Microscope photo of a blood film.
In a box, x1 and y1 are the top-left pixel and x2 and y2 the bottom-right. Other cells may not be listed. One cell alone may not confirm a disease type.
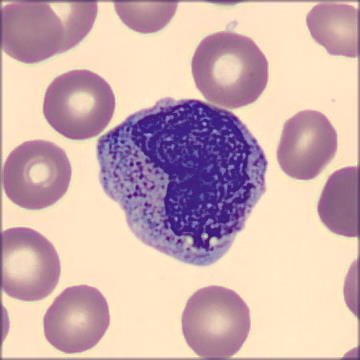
Acute promyelocytic leukemia (AML-M3) cell: x1=94 y1=95 x2=270 y2=268